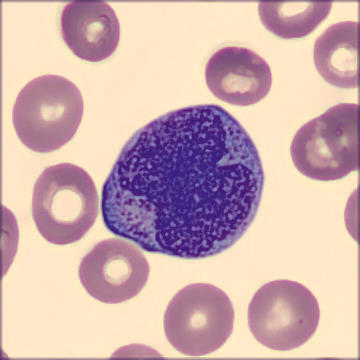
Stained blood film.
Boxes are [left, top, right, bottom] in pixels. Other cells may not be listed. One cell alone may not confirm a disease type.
[99, 103, 267, 261]: acute promyelocytic leukemia (AML-M3) cell